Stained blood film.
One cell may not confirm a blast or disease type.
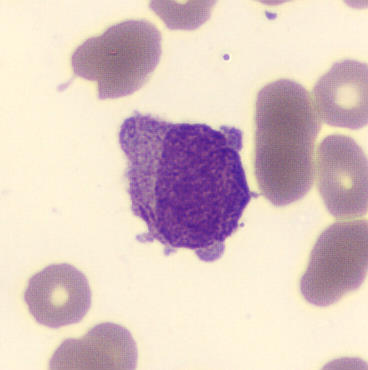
The cell is an acute promyelocytic leukemia (AML-M3) cell.